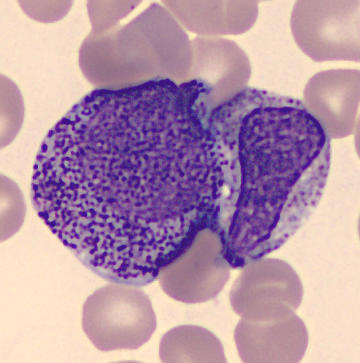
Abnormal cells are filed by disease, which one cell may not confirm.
Microscope photo of a blood film.
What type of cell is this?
This is a myelocyte.